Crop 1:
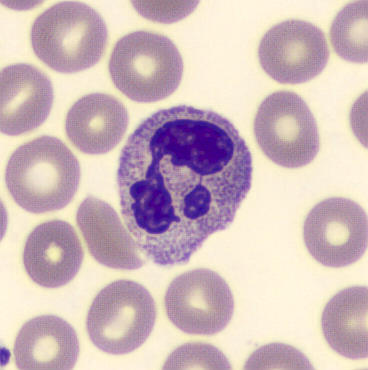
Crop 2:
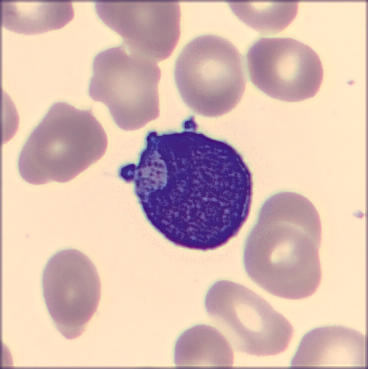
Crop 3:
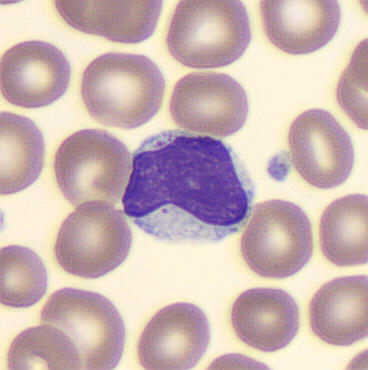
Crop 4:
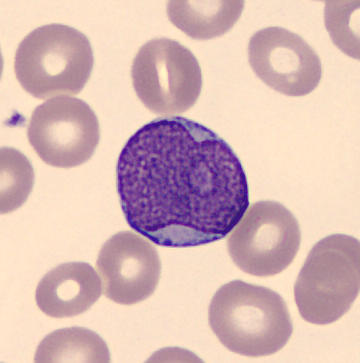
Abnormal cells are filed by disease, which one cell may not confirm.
Cells from blood smears; they may come from different patients.
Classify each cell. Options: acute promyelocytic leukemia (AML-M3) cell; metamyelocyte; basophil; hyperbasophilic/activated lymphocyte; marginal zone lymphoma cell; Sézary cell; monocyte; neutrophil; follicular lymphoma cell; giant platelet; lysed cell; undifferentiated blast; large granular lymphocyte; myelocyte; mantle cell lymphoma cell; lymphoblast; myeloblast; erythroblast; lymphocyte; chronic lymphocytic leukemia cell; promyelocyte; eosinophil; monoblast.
Crop 1: neutrophil
Crop 2: acute promyelocytic leukemia (AML-M3) cell
Crop 3: large granular lymphocyte
Crop 4: myeloblast